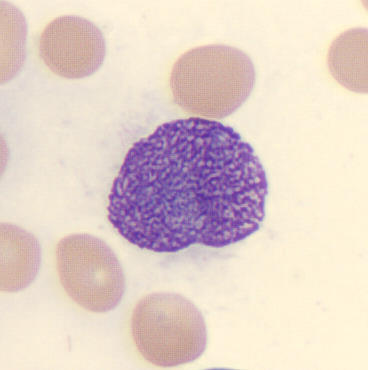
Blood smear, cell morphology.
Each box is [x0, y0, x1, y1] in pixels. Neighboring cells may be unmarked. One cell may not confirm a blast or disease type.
[105, 112, 272, 271]: lysed cell